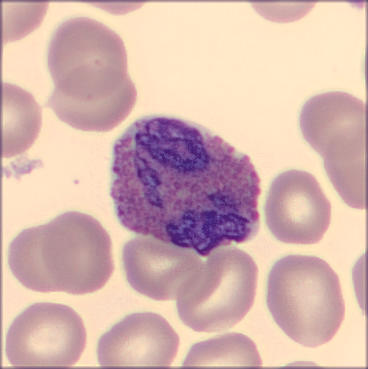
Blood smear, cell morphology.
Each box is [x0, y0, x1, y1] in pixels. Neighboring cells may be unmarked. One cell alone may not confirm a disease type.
Eosinophil: [107, 114, 260, 259]